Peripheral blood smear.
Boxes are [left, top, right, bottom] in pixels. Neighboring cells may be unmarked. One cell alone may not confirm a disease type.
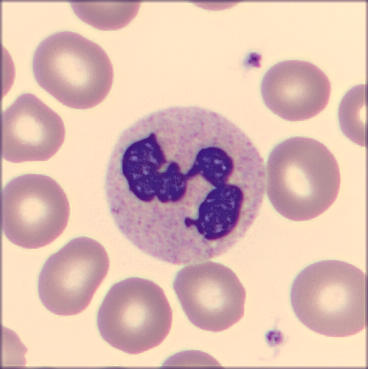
Neutrophil: [103, 105, 266, 265]